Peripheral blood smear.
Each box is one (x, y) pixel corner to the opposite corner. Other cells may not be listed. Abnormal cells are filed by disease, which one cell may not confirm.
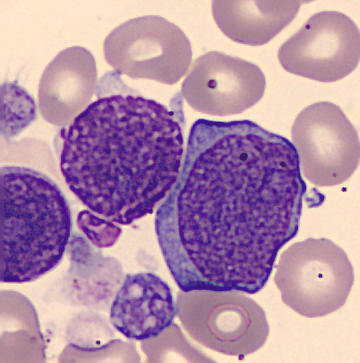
3 cells are marked: myeloblast (3).
(0, 143) to (71, 290): myeloblast
(56, 72) to (185, 224): myeloblast
(154, 117) to (303, 294): myeloblast